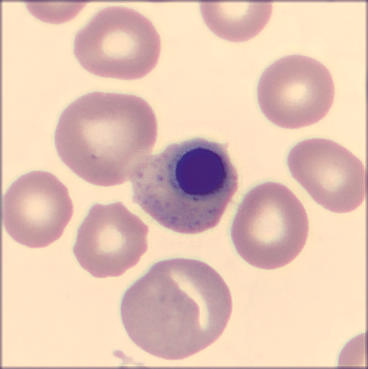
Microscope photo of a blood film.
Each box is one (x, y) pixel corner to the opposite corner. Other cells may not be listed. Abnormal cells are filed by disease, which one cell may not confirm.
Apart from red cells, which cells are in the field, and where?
Erythroblast: (130, 135) to (238, 234)